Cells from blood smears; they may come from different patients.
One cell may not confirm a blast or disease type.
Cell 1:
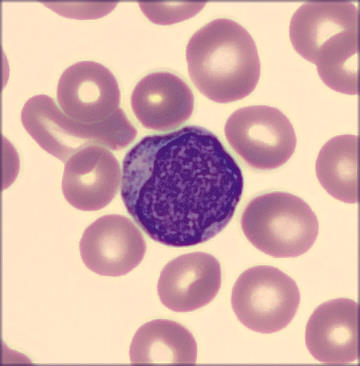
Myelocyte.
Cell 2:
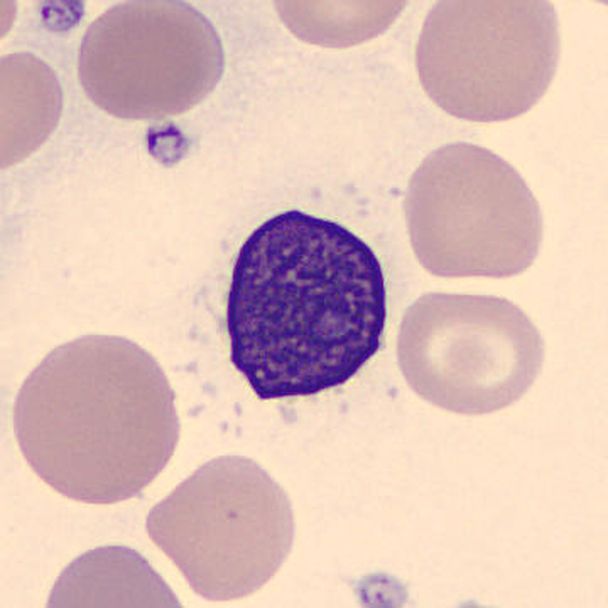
Lysed cell.